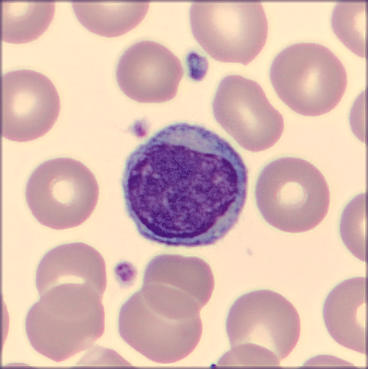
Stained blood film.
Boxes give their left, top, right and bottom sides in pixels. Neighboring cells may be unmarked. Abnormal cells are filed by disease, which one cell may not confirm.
Chronic lymphocytic leukemia cell: left=120, top=121, right=249, bottom=249